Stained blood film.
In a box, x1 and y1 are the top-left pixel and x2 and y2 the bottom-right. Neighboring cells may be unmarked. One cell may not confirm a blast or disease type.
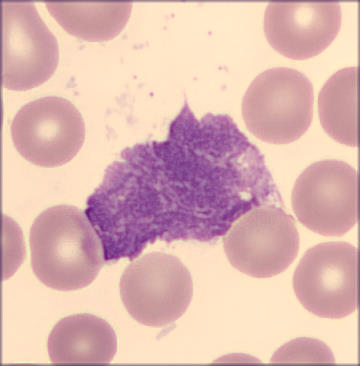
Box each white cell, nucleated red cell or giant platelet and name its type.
Lysed cell: x1=84 y1=108 x2=273 y2=266